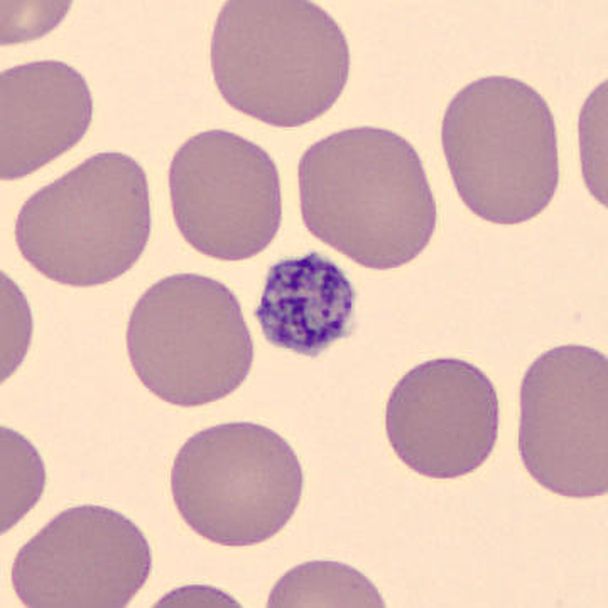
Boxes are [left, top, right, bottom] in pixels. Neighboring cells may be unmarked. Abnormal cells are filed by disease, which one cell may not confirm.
Peripheral blood smear.
[253, 253, 358, 356]: giant platelet